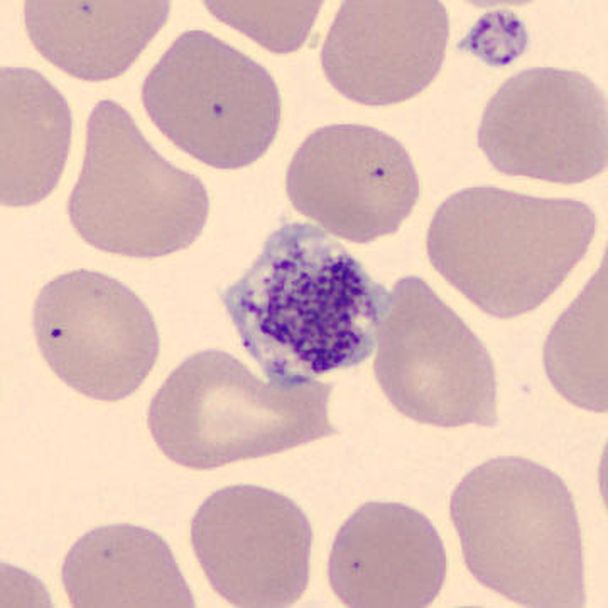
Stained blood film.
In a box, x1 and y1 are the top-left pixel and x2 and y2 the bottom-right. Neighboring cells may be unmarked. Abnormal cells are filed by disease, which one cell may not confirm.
Giant platelet: x1=223 y1=219 x2=381 y2=385